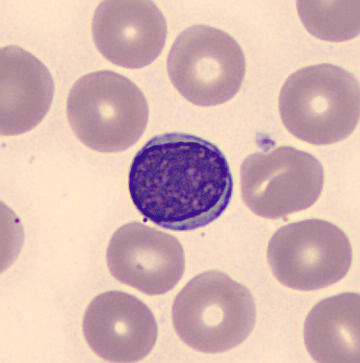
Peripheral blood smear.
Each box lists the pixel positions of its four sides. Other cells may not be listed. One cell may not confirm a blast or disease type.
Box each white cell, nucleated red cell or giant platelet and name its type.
Chronic lymphocytic leukemia cell: left=126, top=130, right=234, bottom=231